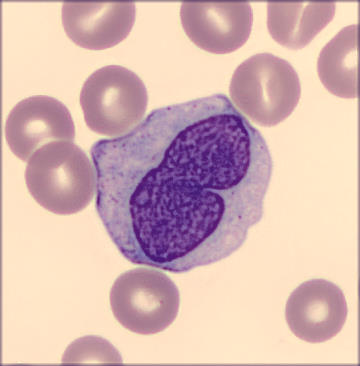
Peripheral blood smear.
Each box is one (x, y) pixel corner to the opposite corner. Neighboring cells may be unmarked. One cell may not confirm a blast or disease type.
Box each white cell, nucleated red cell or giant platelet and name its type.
Monocyte: (90, 92) to (273, 275)